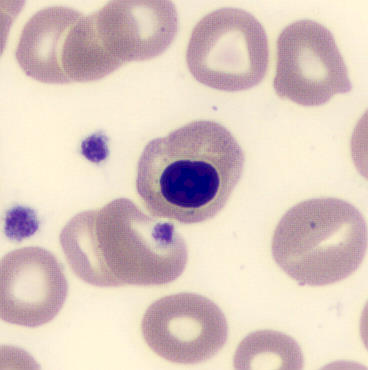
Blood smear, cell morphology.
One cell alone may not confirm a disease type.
Cell type: erythroblast.